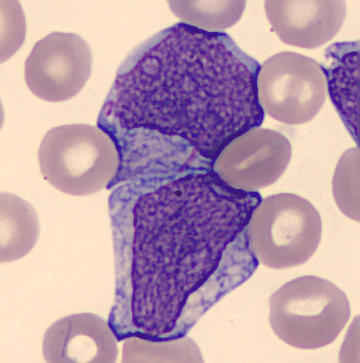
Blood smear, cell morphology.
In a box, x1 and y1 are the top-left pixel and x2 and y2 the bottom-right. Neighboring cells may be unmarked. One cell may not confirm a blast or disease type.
Myeloblast: x1=67 y1=16 x2=271 y2=174
Myeloblast: x1=102 y1=171 x2=264 y2=363